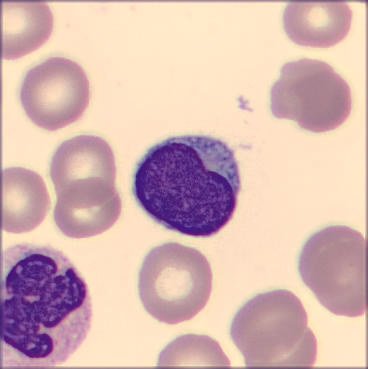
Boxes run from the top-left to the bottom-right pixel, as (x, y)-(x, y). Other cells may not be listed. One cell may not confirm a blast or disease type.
Microscope photo of a blood film.
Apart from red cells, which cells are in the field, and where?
Neutrophil: (1, 232)-(108, 358)
Chronic lymphocytic leukemia cell: (130, 132)-(242, 239)